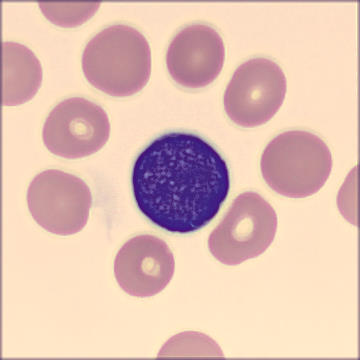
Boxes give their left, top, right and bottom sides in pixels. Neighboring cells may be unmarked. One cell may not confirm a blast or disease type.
Stained blood film.
Lymphoblast: left=129, top=129, right=231, bottom=234